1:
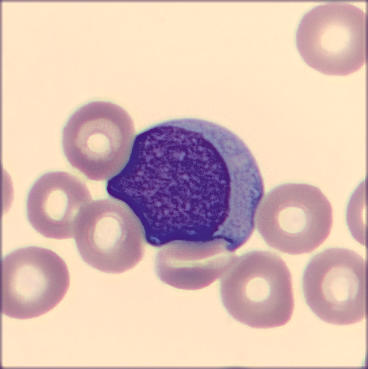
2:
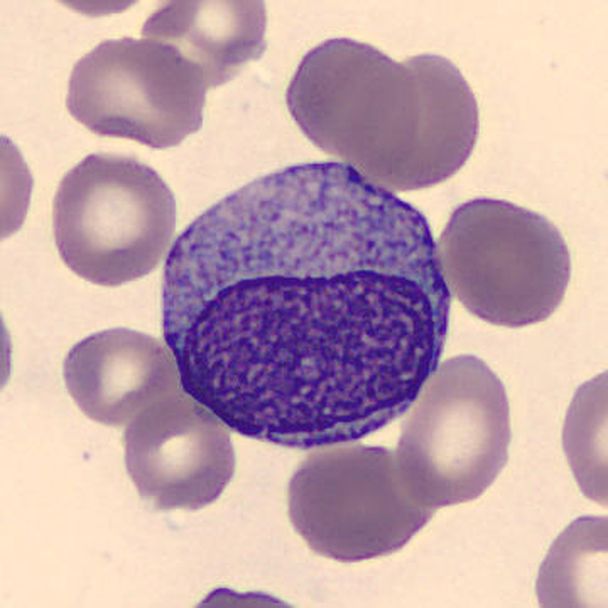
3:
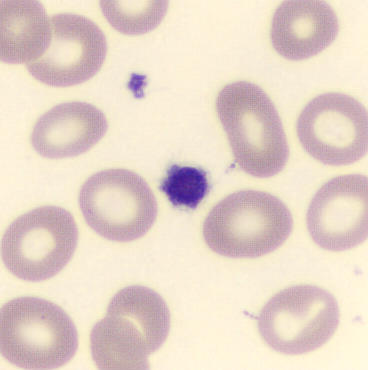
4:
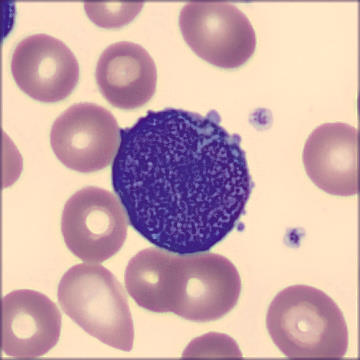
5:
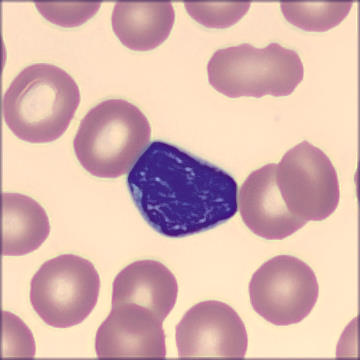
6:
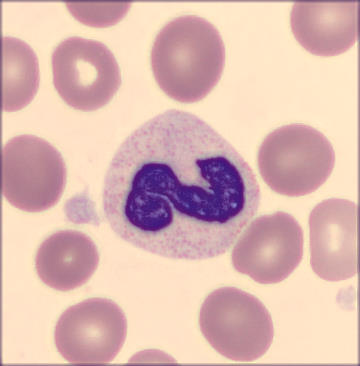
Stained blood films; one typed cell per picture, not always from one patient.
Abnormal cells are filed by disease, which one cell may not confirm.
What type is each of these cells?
1: myeloblast
2: myelocyte
3: giant platelet
4: acute promyelocytic leukemia (AML-M3) cell
5: chronic lymphocytic leukemia cell
6: neutrophil